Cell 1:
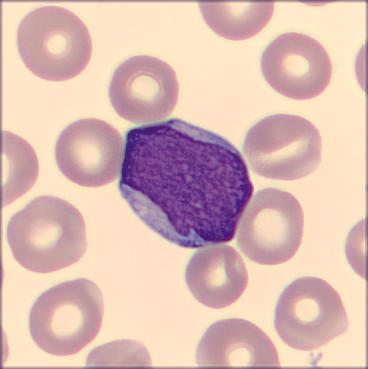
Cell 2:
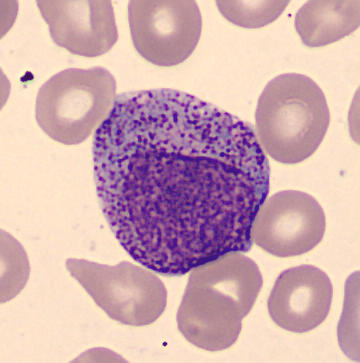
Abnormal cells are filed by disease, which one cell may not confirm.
Cells from blood smears; they may come from different patients.
Cell 1: myeloblast
Cell 2: promyelocyte